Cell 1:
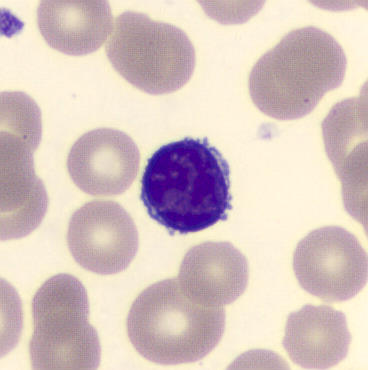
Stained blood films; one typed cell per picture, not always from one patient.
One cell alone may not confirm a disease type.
Chronic lymphocytic leukemia cell.
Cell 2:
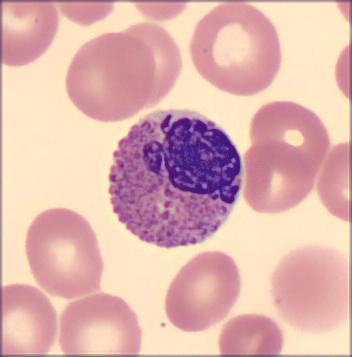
Eosinophil.
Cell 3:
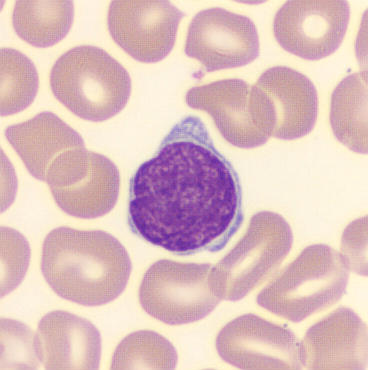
Sézary cell.